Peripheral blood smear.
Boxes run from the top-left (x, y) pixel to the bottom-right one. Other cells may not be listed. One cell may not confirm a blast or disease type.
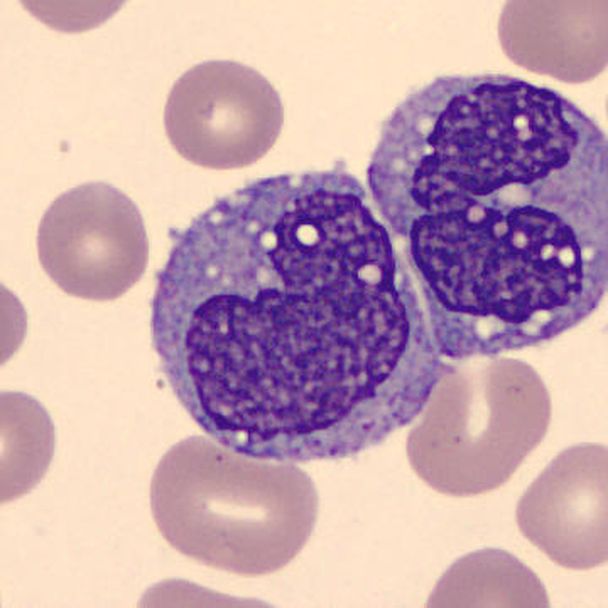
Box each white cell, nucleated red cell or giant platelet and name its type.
Monoblast: (147, 166) to (438, 467)
Monoblast: (367, 69) to (607, 359)